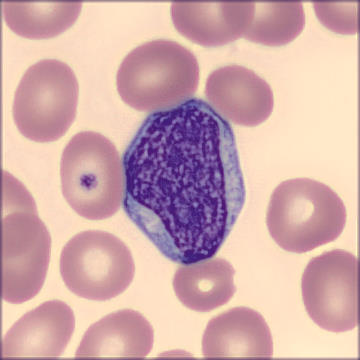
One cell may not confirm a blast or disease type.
Peripheral blood smear.
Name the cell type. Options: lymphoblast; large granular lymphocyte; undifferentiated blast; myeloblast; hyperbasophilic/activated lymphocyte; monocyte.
The cell is an undifferentiated blast.